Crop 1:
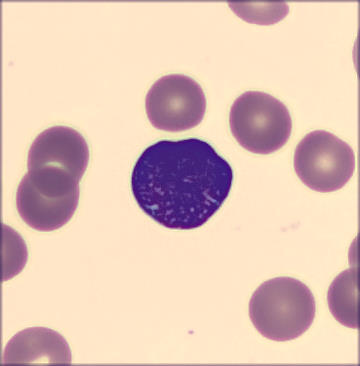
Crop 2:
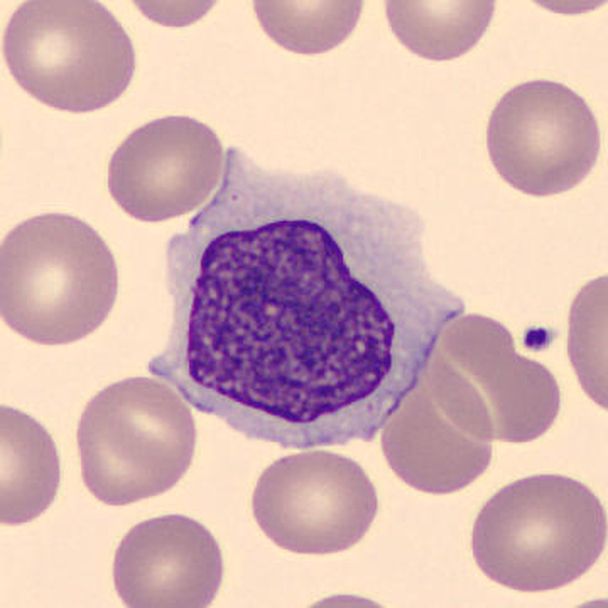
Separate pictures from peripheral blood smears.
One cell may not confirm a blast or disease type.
Crop 1: follicular lymphoma cell
Crop 2: hyperbasophilic/activated lymphocyte